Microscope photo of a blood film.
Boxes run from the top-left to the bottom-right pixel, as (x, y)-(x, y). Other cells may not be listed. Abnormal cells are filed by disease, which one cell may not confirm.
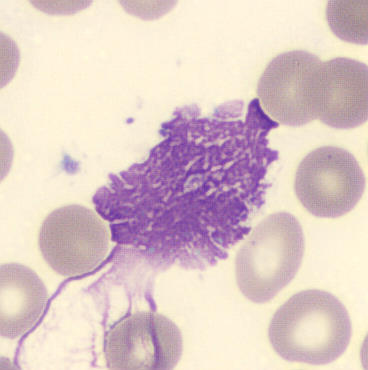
Lysed cell: (92, 99)-(282, 275)